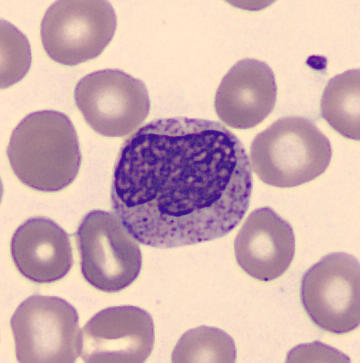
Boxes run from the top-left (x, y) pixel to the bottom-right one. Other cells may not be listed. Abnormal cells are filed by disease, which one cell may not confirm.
Peripheral blood smear.
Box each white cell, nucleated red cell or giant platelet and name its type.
Metamyelocyte: (109, 111) to (253, 249)